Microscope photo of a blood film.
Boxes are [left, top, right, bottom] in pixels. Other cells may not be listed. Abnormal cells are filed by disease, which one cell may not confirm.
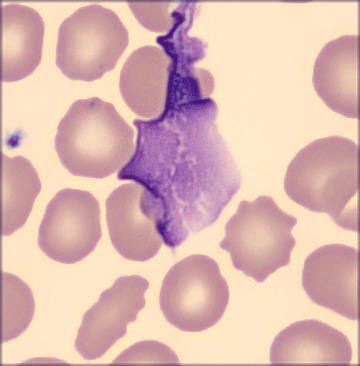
[120, 101, 242, 246]: lysed cell